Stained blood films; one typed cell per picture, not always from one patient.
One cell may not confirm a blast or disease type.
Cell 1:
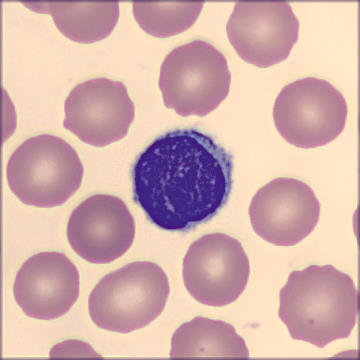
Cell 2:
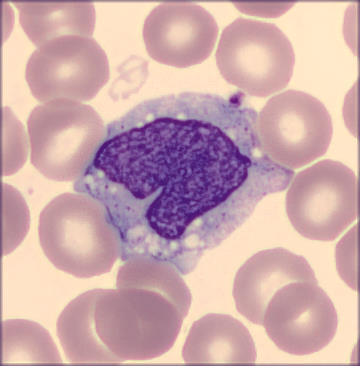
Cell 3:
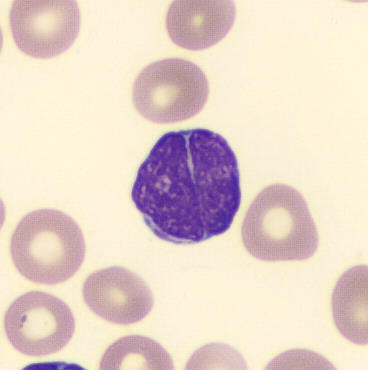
Cell 1: chronic lymphocytic leukemia cell
Cell 2: monocyte
Cell 3: mantle cell lymphoma cell